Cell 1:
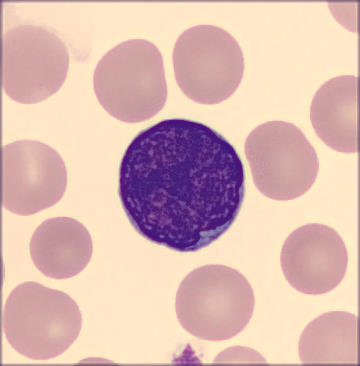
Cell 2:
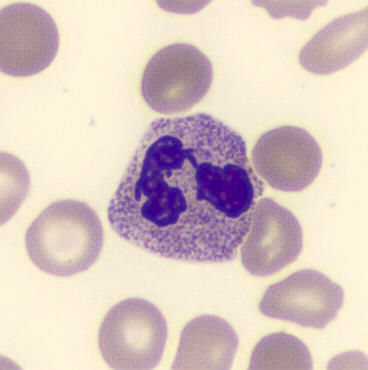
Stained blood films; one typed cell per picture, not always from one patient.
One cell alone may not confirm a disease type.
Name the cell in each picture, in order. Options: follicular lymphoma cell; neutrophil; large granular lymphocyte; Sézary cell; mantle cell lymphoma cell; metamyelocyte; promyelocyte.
Cell 1: Sézary cell
Cell 2: neutrophil